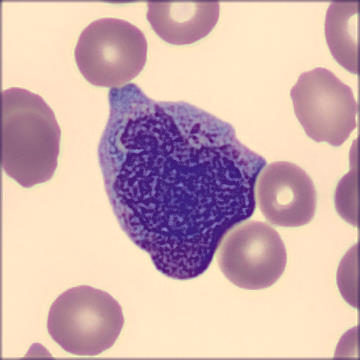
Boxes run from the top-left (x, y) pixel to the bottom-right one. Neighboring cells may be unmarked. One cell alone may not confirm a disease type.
Peripheral blood smear.
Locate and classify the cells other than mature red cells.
Acute promyelocytic leukemia (AML-M3) cell: (95, 83) to (262, 283)